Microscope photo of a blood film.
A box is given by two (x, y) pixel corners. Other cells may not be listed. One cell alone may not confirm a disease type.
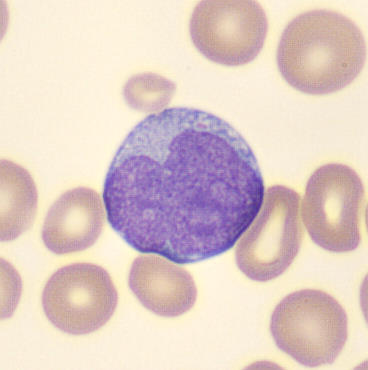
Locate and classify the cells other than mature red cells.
Undifferentiated blast: (96, 100)-(268, 268)